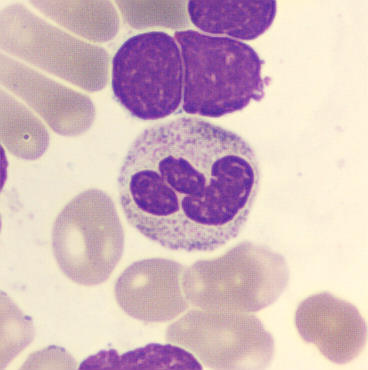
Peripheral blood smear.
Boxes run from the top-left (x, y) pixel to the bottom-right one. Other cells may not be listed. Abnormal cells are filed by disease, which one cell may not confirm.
Neutrophil: (115, 115) to (263, 255)